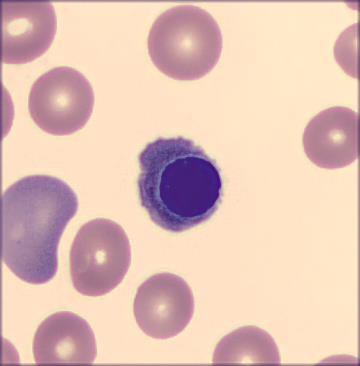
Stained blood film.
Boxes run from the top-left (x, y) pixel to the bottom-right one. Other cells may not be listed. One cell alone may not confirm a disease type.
Erythroblast: (135, 135) to (222, 233)